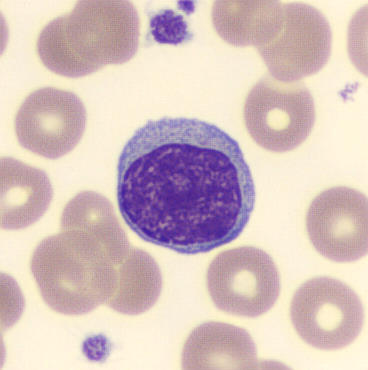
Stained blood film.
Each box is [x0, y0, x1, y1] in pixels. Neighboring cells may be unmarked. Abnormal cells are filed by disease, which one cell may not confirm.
[114, 114, 259, 257]: marginal zone lymphoma cell